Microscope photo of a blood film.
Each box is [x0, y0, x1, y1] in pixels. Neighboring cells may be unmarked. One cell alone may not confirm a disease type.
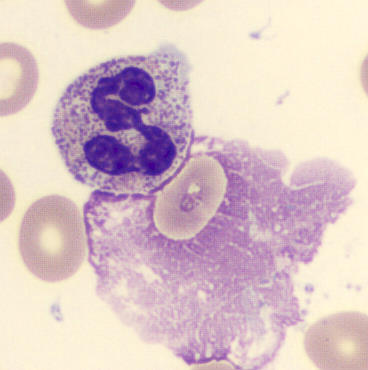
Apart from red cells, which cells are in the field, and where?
Neutrophil: [49, 48, 193, 194]
Lysed cell: [65, 170, 343, 370]